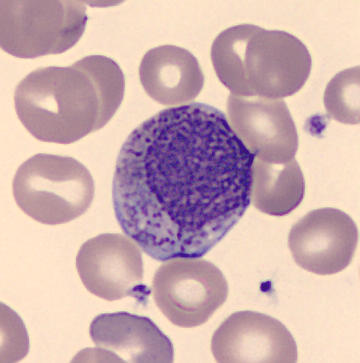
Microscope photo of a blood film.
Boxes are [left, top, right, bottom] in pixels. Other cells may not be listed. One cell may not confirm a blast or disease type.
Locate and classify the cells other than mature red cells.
Myelocyte: [110, 103, 254, 260]